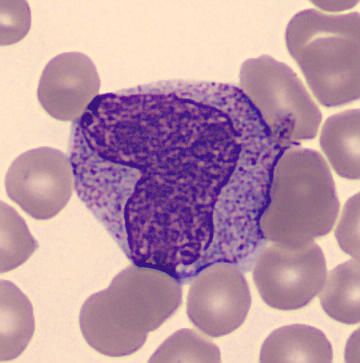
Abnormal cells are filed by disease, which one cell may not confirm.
Blood smear, cell morphology.
This is a hyperbasophilic/activated lymphocyte.